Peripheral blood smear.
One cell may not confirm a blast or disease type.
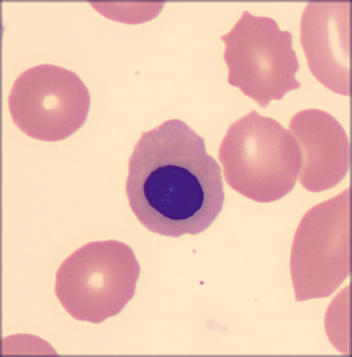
Erythroblast.